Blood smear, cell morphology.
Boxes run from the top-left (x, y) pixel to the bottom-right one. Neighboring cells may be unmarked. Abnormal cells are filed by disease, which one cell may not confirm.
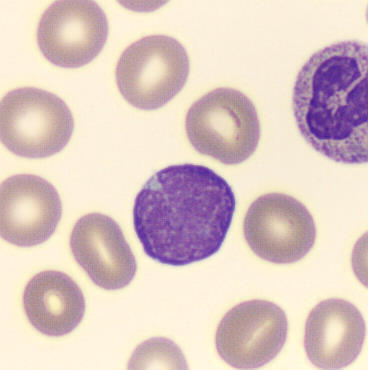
(130, 161) to (239, 268): follicular lymphoma cell